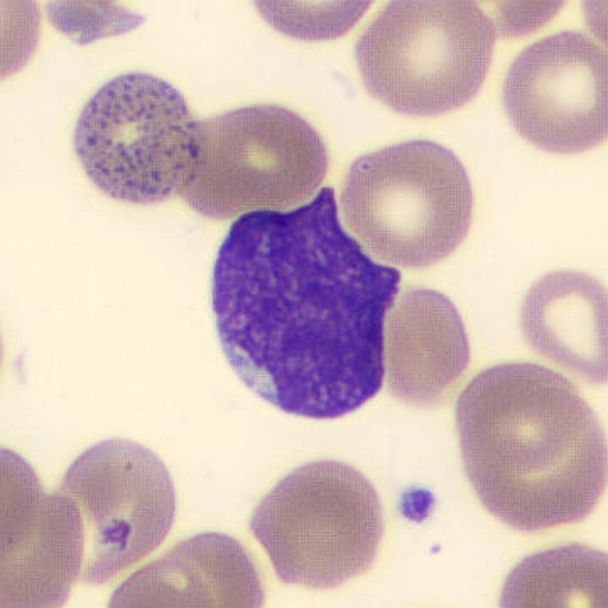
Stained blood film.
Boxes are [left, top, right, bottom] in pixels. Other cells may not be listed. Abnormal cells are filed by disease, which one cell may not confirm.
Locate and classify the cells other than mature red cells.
Undifferentiated blast: [204, 191, 404, 425]